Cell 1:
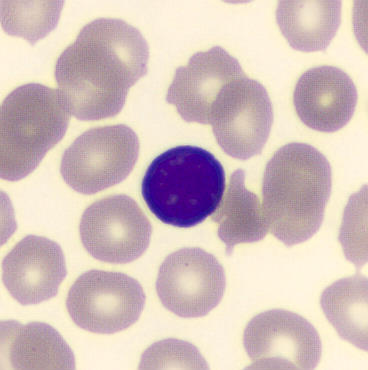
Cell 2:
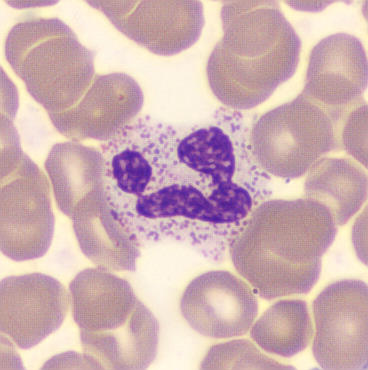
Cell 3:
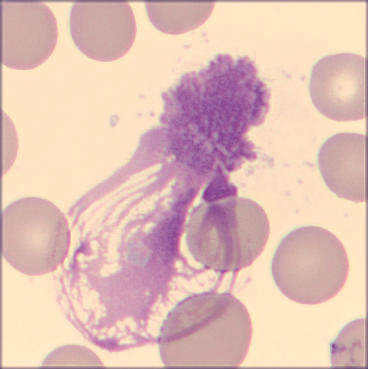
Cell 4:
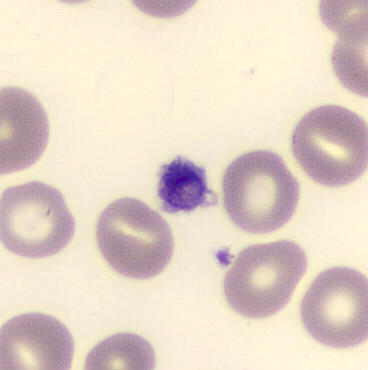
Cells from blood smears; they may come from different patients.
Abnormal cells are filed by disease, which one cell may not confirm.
Cell 1: chronic lymphocytic leukemia cell
Cell 2: neutrophil
Cell 3: lysed cell
Cell 4: giant platelet